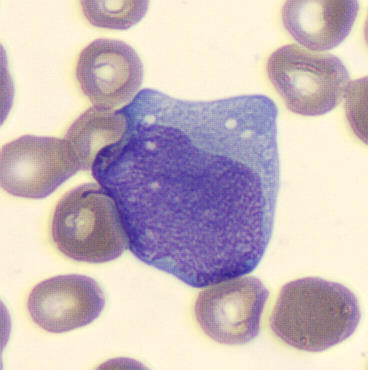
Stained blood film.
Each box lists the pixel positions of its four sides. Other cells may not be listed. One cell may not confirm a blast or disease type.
Monoblast: left=92, top=84, right=287, bottom=291